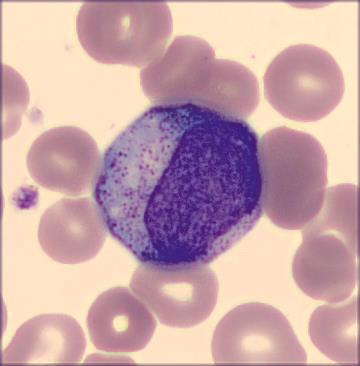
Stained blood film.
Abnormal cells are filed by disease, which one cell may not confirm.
Myelocyte.